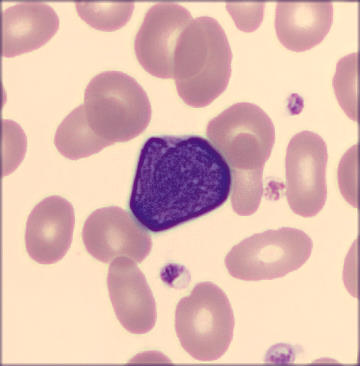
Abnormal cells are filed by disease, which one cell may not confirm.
Stained blood film.
The cell is a lymphoblast.